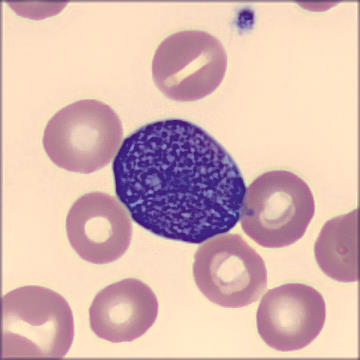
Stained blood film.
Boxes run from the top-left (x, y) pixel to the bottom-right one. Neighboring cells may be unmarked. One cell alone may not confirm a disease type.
Undifferentiated blast: (111, 116) to (246, 245)